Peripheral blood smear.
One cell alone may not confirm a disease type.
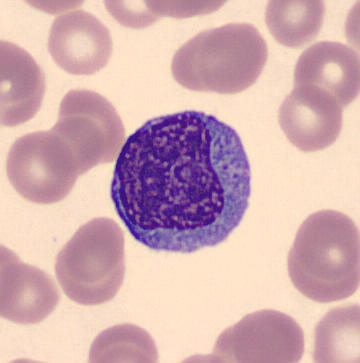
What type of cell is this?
Hyperbasophilic/activated lymphocyte.